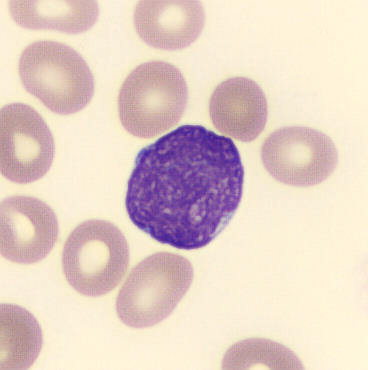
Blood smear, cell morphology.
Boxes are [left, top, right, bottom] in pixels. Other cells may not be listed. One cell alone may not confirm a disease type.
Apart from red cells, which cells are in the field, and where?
Mantle cell lymphoma cell: [123, 122, 247, 253]